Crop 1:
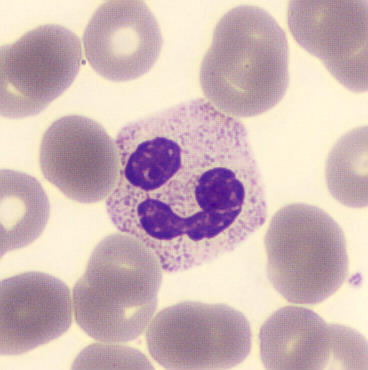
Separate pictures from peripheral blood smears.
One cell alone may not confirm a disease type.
Neutrophil.
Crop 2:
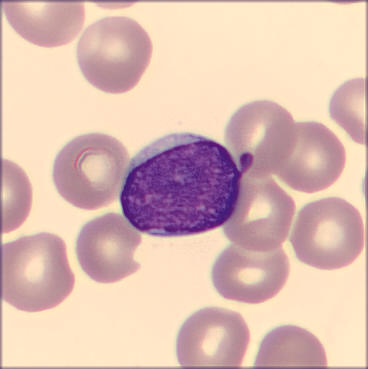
Lymphocyte.